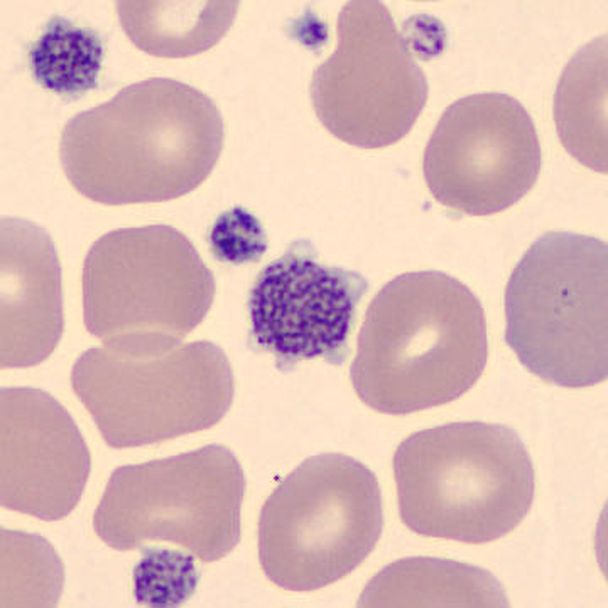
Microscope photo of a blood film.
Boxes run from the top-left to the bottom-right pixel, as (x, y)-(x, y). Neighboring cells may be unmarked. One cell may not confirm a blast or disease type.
Giant platelet: (244, 248)-(366, 371)